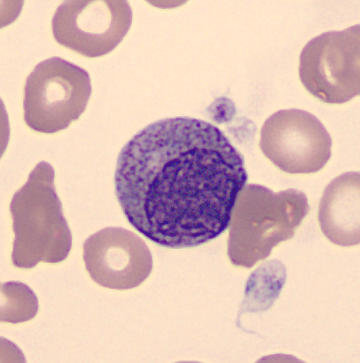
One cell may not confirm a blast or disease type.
Blood smear, cell morphology.
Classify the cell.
Myelocyte.